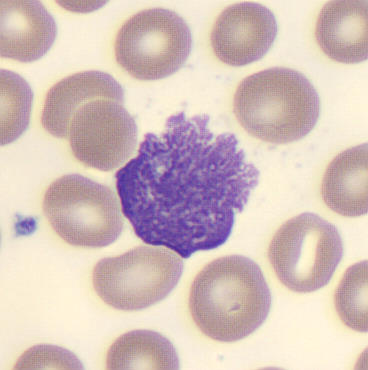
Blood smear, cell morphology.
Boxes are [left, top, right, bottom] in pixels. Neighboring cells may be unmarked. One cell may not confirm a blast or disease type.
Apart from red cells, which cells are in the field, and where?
Lysed cell: [112, 110, 261, 261]